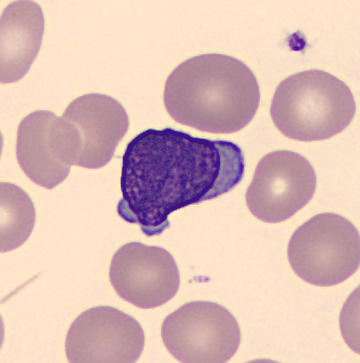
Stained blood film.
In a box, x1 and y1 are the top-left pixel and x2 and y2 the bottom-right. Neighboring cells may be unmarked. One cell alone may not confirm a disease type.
x1=117 y1=124 x2=243 y2=237: Sézary cell